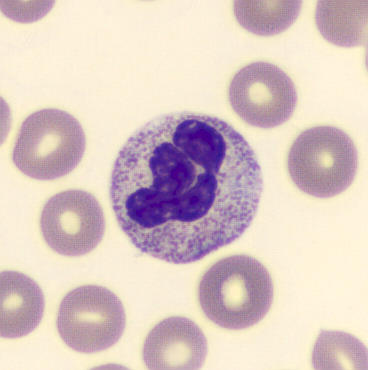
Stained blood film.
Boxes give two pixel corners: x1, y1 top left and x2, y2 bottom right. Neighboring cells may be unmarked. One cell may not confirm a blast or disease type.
Neutrophil: x1=106 y1=109 x2=265 y2=267